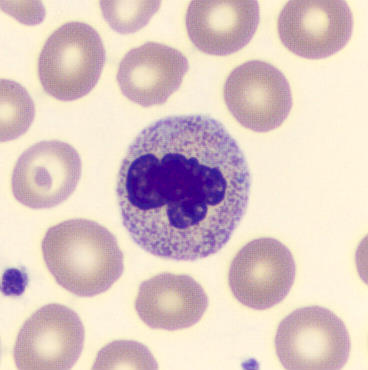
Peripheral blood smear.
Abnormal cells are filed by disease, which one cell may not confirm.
Cell type: neutrophil.